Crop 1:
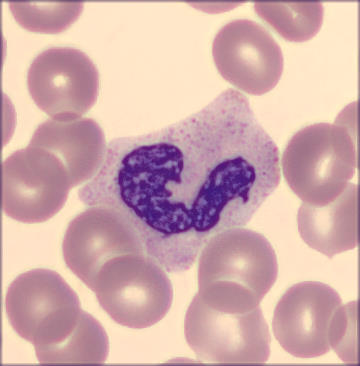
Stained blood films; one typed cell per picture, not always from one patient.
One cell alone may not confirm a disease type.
Neutrophil.
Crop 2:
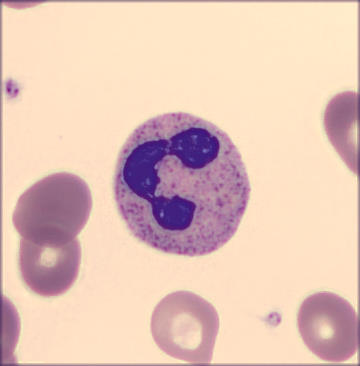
Neutrophil.